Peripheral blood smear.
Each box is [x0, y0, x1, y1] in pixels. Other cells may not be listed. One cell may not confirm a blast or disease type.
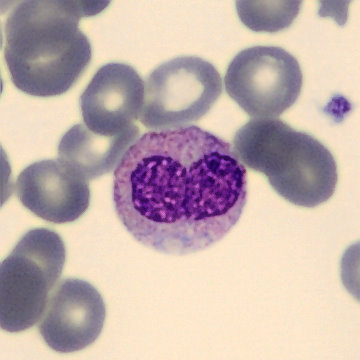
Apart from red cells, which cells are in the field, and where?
Metamyelocyte: [110, 123, 250, 257]